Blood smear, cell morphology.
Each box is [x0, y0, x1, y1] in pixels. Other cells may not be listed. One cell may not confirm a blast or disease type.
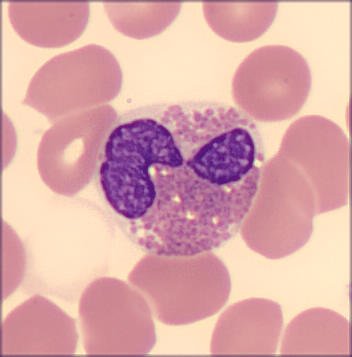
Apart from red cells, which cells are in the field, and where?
Eosinophil: [97, 96, 263, 258]